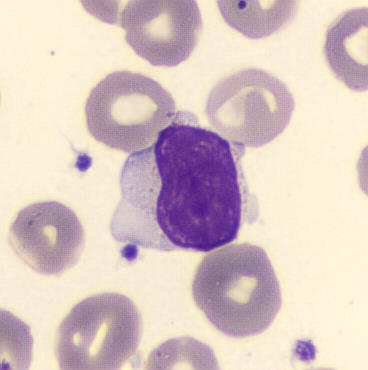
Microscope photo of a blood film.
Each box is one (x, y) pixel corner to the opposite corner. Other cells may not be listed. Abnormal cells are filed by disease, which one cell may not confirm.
(111, 107) to (252, 254): hyperbasophilic/activated lymphocyte